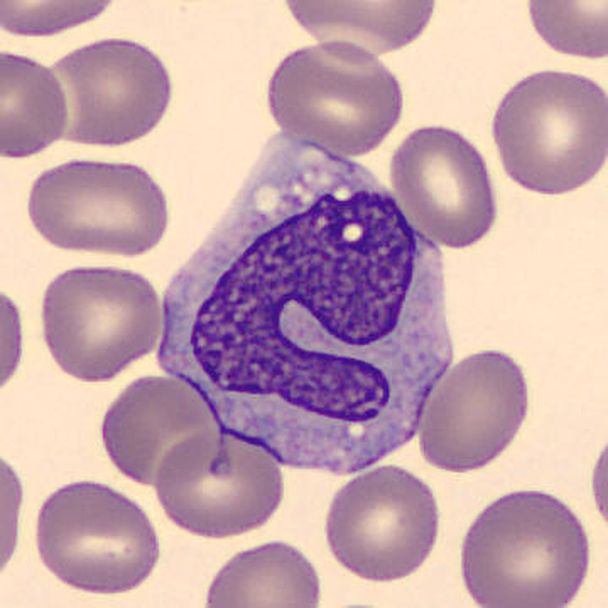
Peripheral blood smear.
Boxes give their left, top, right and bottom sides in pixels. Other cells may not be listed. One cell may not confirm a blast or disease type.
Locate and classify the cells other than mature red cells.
Monocyte: left=159, top=137, right=452, bottom=480